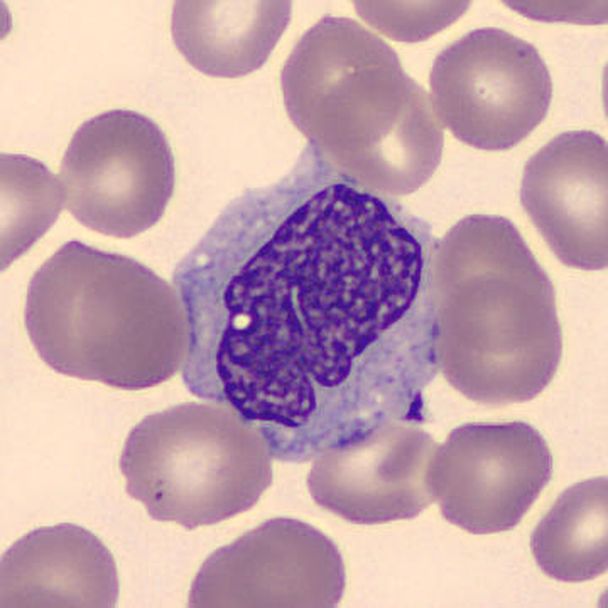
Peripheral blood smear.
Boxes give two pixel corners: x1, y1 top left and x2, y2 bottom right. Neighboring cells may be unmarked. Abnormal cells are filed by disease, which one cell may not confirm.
Monocyte: x1=174 y1=144 x2=443 y2=468